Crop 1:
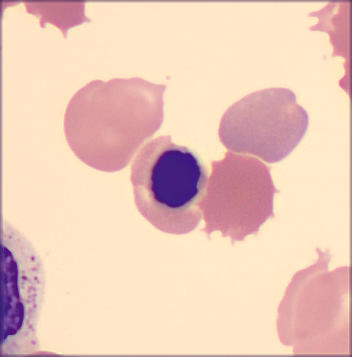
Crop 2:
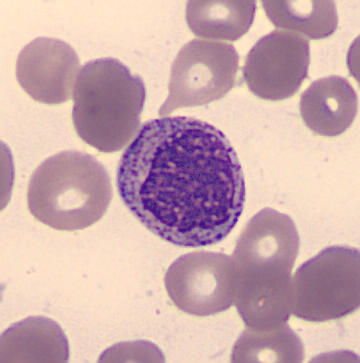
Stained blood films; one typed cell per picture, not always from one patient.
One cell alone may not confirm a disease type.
Crop 1: erythroblast
Crop 2: myelocyte